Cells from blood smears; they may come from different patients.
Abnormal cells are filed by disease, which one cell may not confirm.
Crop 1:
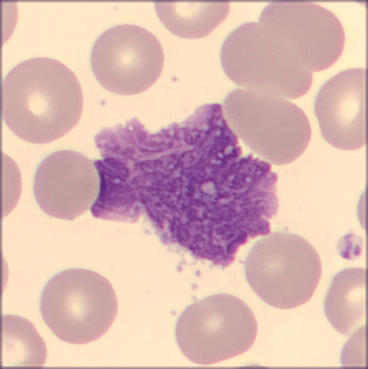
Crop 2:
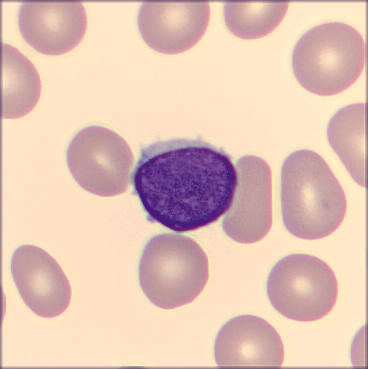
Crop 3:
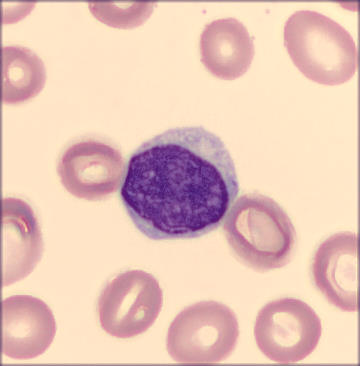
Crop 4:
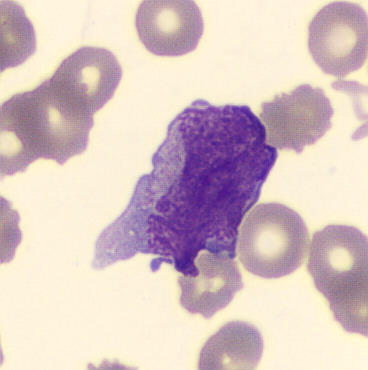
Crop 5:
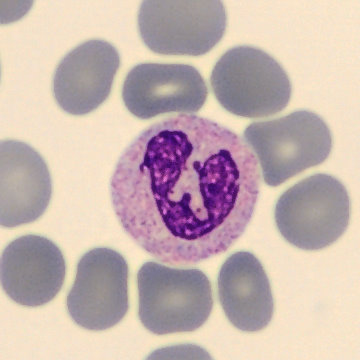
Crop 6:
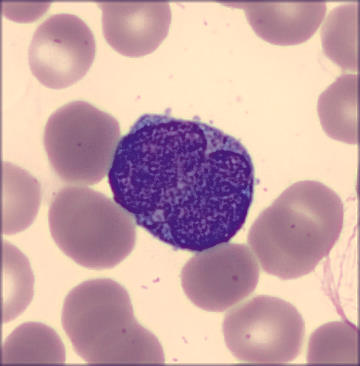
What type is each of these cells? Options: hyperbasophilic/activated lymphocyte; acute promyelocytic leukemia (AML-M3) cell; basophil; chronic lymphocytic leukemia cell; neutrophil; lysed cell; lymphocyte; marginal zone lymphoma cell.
Crop 1: lysed cell
Crop 2: lymphocyte
Crop 3: chronic lymphocytic leukemia cell
Crop 4: acute promyelocytic leukemia (AML-M3) cell
Crop 5: neutrophil
Crop 6: acute promyelocytic leukemia (AML-M3) cell